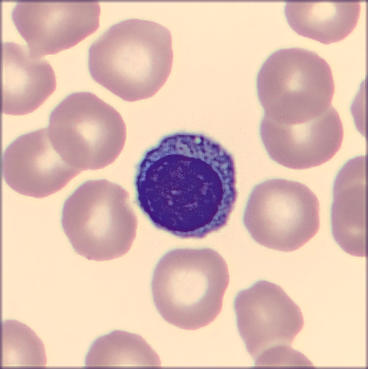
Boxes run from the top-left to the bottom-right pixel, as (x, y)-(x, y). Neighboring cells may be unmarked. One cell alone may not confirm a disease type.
Microscope photo of a blood film.
(133, 128)-(238, 239): lymphocyte